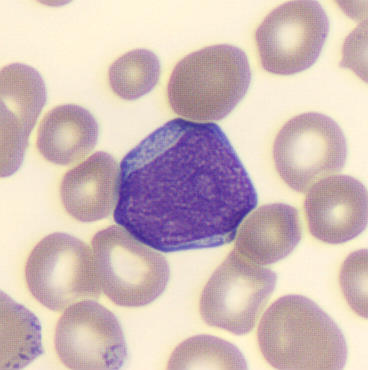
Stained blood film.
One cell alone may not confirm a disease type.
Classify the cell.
Undifferentiated blast.